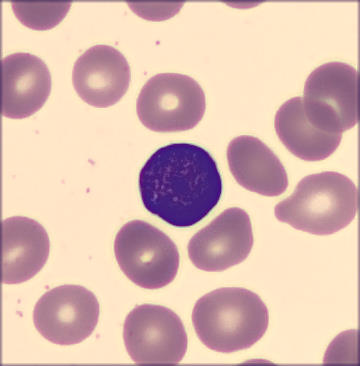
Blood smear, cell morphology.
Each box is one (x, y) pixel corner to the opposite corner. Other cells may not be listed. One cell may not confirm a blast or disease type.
(135, 140) to (222, 227): follicular lymphoma cell